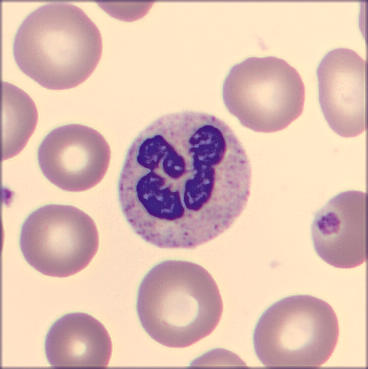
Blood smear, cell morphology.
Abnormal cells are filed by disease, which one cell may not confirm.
This is a neutrophil.